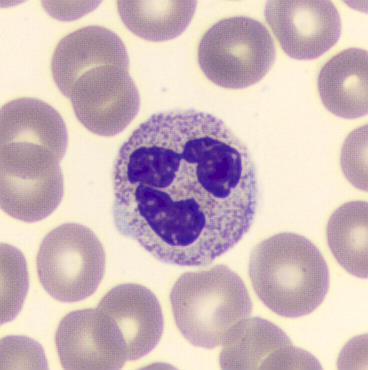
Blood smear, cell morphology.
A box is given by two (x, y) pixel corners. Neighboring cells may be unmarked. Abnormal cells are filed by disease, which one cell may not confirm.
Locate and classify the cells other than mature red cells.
Neutrophil: (109, 107)-(261, 269)